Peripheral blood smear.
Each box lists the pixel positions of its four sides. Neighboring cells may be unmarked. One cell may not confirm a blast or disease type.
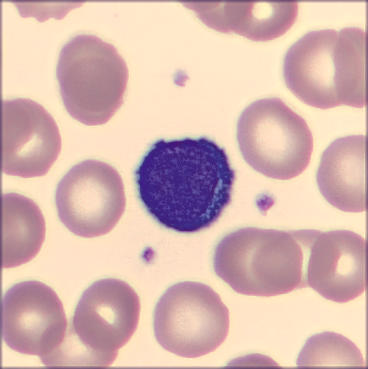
Lymphocyte: left=132, top=133, right=235, bottom=233